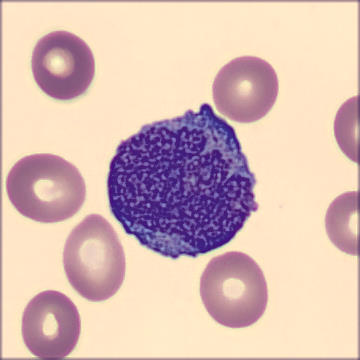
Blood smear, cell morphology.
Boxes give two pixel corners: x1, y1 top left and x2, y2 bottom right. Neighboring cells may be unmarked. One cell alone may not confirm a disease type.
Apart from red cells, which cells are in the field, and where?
Acute promyelocytic leukemia (AML-M3) cell: x1=105 y1=105 x2=258 y2=261